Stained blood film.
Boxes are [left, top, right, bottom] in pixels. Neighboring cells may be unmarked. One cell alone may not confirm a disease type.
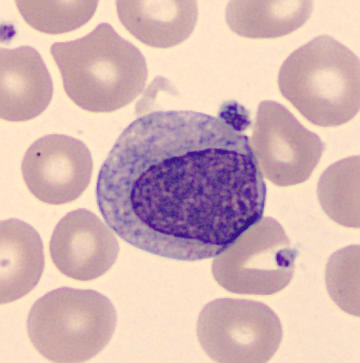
Myelocyte: [93, 106, 267, 263]